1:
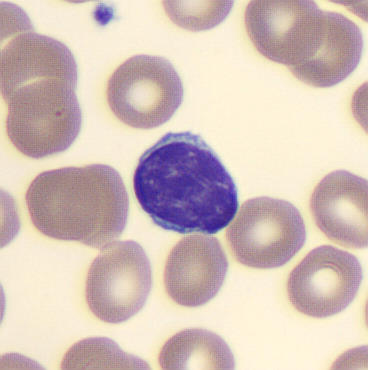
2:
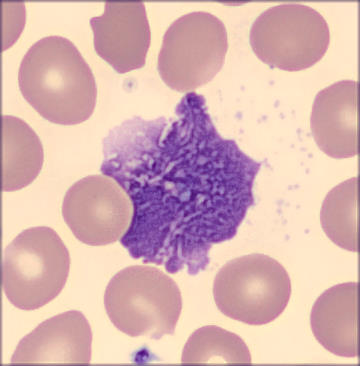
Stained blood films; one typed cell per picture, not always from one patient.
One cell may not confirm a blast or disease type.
1: chronic lymphocytic leukemia cell
2: lysed cell